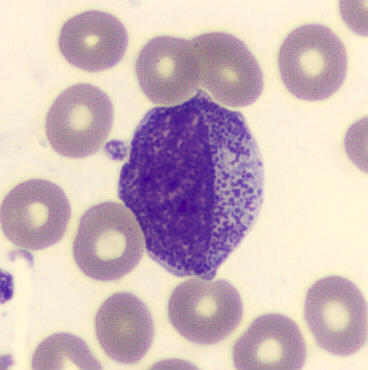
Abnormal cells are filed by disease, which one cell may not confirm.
Peripheral blood smear.
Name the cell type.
This is a promyelocyte.